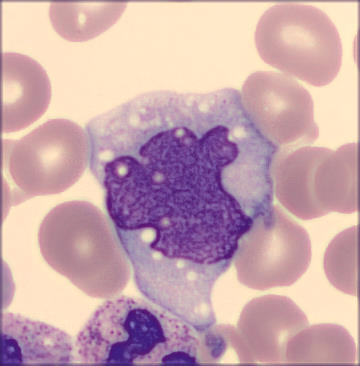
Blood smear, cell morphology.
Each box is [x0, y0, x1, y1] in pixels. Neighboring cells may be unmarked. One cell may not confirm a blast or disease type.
Monocyte: [90, 85, 274, 314]